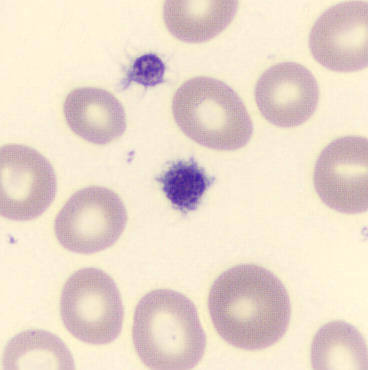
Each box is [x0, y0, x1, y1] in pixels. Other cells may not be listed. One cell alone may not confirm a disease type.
Blood smear, cell morphology.
[143, 147, 225, 212]: giant platelet